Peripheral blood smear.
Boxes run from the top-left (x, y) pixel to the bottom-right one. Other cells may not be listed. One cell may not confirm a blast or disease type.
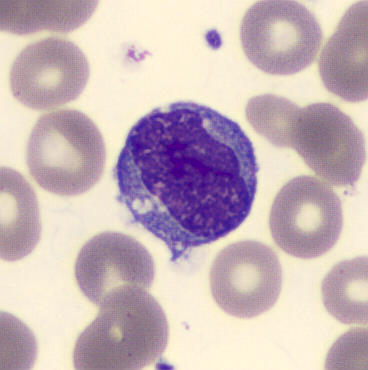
Monocyte: (112, 98) to (260, 266)